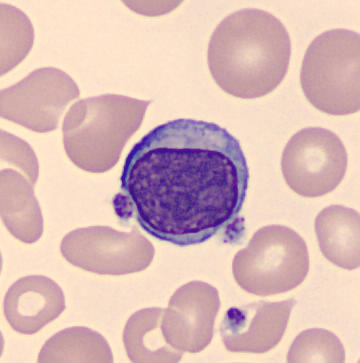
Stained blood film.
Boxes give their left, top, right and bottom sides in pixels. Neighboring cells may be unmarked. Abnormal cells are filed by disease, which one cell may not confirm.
Hyperbasophilic/activated lymphocyte: left=117, top=115, right=251, bottom=248